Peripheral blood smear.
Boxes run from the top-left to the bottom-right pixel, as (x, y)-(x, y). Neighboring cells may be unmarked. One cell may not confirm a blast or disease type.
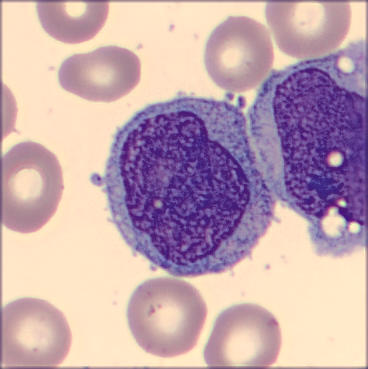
(101, 88)-(278, 279): monoblast
(241, 34)-(368, 220): monoblast